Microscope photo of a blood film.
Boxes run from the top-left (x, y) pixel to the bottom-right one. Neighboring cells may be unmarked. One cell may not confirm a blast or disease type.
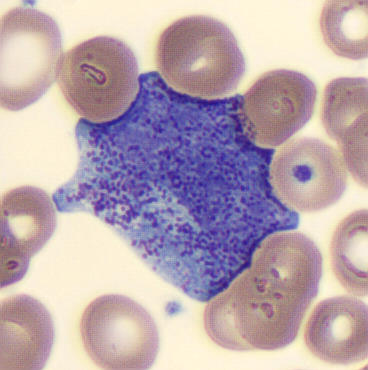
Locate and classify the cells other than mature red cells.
Promyelocyte: (54, 68) to (300, 302)